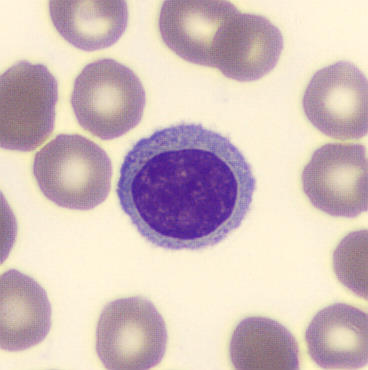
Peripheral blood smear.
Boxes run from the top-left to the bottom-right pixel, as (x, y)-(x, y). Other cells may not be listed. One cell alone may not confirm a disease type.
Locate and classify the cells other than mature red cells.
Lymphocyte: (115, 118)-(259, 254)